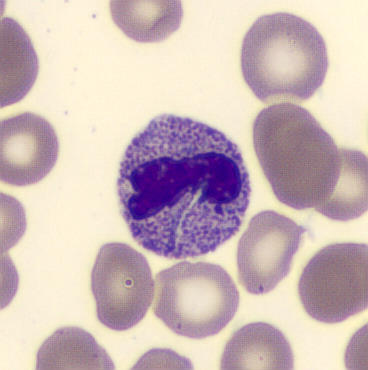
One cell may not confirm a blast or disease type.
Peripheral blood smear.
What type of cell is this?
This is a neutrophil.